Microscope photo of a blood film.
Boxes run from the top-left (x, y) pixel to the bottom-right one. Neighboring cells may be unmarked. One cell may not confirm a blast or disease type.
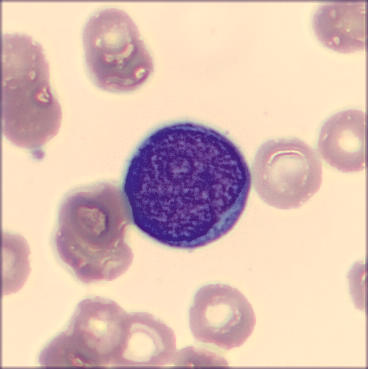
Lymphoblast: (120, 117) to (254, 253)